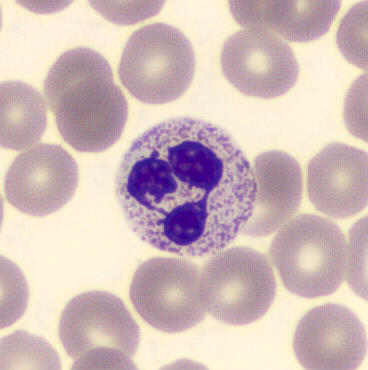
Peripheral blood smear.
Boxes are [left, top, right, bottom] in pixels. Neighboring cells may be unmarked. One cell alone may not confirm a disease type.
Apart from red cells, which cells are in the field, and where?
Neutrophil: [113, 115, 256, 260]